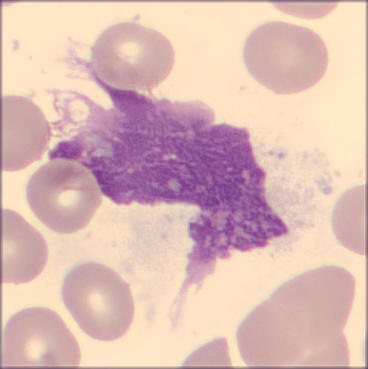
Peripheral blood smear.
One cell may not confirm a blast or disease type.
Lysed cell.